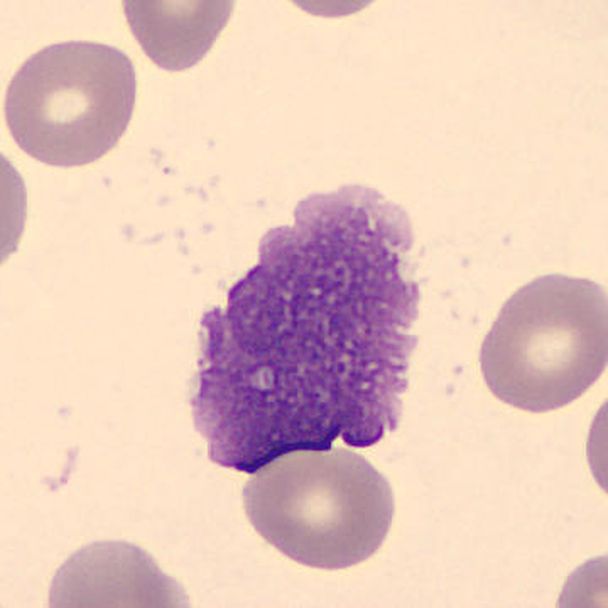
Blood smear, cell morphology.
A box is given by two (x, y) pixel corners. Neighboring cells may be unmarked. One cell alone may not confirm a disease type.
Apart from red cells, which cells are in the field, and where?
Lysed cell: (189, 187)-(423, 477)